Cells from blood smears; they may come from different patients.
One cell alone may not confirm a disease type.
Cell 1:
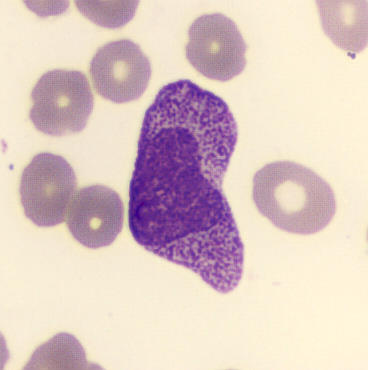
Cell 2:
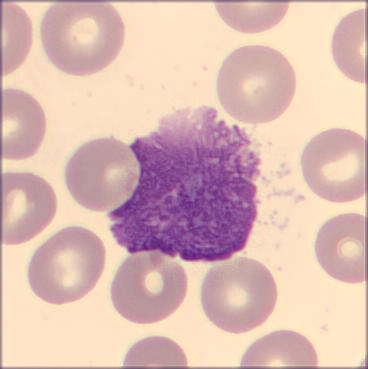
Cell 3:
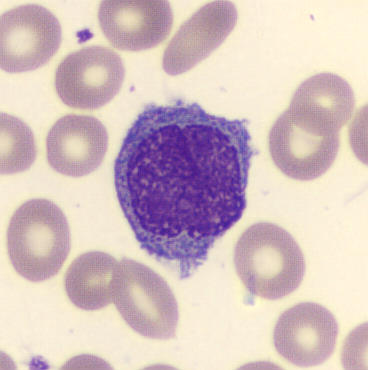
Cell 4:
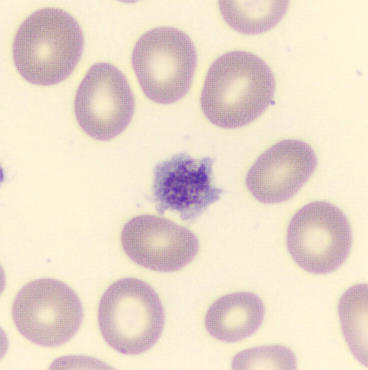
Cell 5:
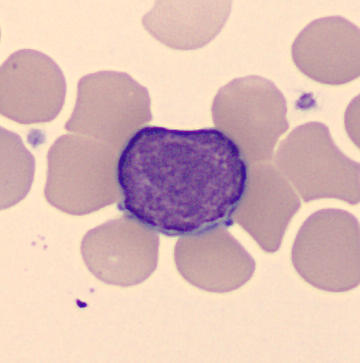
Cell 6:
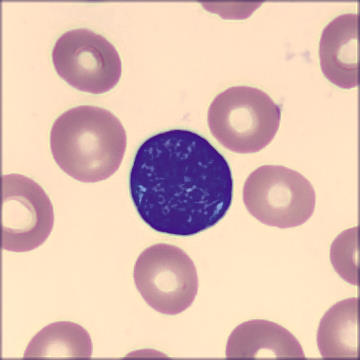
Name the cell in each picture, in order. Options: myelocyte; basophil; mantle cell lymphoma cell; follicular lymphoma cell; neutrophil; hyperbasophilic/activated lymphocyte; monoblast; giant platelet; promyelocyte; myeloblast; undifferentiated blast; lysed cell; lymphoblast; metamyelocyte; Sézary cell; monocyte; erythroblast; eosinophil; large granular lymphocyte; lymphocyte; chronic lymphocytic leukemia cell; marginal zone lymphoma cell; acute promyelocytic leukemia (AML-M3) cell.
Cell 1: acute promyelocytic leukemia (AML-M3) cell
Cell 2: lysed cell
Cell 3: monocyte
Cell 4: giant platelet
Cell 5: chronic lymphocytic leukemia cell
Cell 6: undifferentiated blast